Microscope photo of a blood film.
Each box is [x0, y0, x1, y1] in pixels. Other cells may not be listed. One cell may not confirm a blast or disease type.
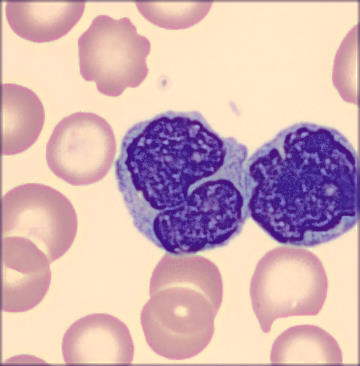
Follicular lymphoma cell: [112, 107, 250, 256]